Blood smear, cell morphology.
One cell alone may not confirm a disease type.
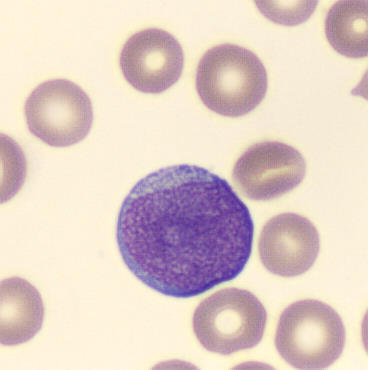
This is an undifferentiated blast.